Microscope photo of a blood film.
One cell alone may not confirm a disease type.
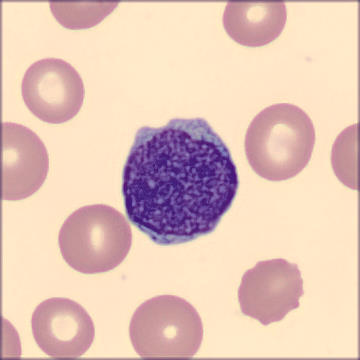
This is an undifferentiated blast.